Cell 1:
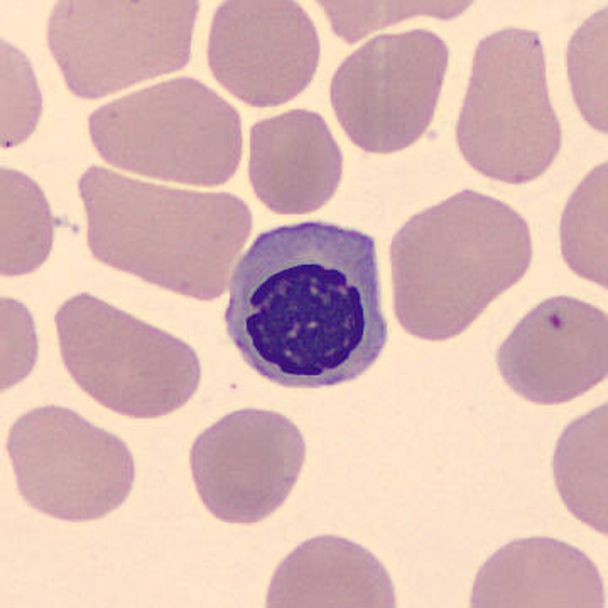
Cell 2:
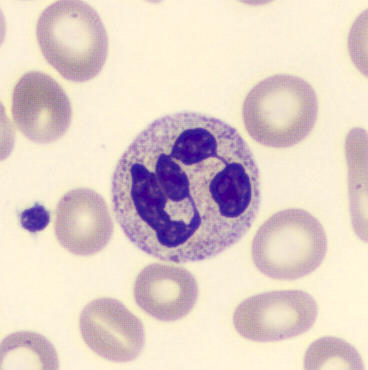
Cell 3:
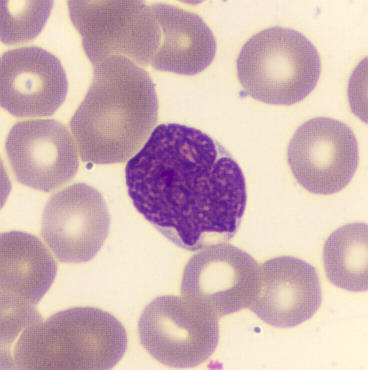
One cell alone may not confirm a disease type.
Separate pictures from peripheral blood smears.
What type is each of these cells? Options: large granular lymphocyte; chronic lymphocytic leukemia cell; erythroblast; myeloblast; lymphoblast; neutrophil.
Cell 1: erythroblast
Cell 2: neutrophil
Cell 3: myeloblast